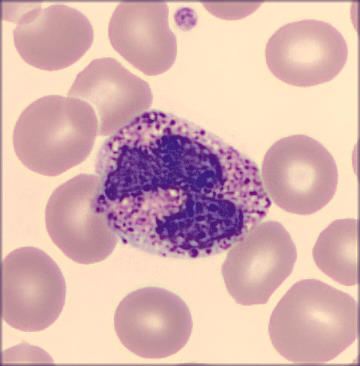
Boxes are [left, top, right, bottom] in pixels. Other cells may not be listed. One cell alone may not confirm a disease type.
Stained blood film.
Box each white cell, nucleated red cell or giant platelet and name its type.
Basophil: [93, 108, 262, 261]